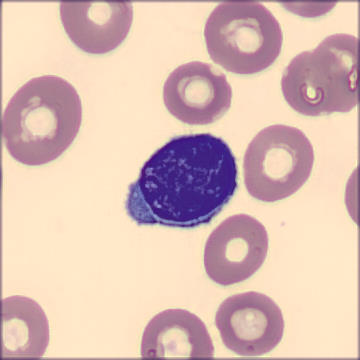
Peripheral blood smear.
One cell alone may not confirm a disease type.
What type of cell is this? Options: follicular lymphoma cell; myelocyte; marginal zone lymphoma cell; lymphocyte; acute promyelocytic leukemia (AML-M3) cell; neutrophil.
Lymphocyte.